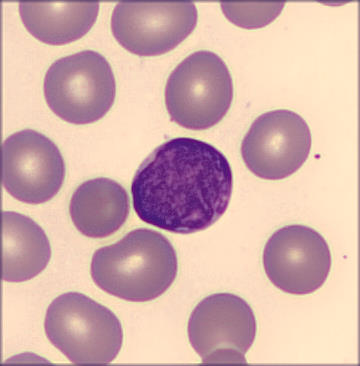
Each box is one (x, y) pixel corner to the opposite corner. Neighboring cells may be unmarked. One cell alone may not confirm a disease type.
Peripheral blood smear.
Follicular lymphoma cell: (129, 135) to (234, 236)